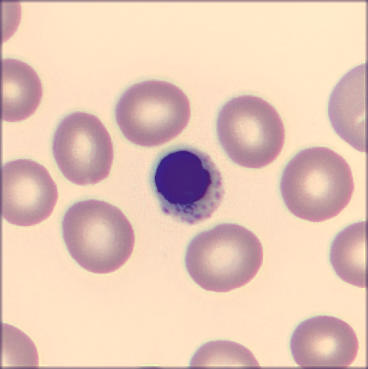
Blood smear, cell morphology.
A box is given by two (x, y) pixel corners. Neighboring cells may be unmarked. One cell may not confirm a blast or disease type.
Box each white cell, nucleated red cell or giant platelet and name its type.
Erythroblast: (149, 145)-(225, 224)